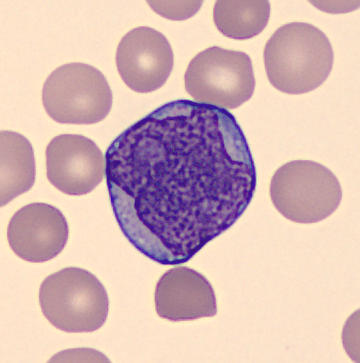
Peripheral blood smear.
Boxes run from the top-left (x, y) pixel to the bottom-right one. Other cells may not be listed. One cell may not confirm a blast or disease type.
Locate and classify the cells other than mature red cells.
Lymphoblast: (101, 97) to (257, 266)